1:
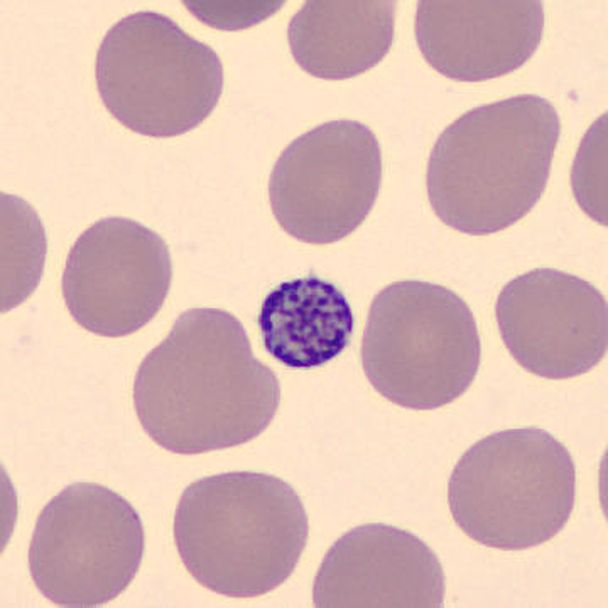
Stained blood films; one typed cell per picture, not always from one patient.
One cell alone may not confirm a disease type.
Giant platelet.
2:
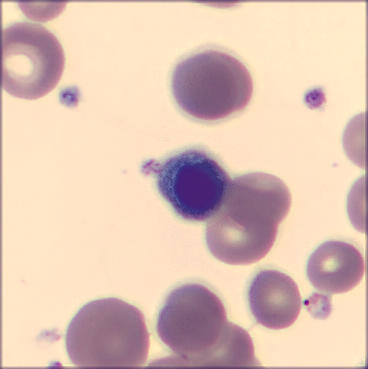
Erythroblast.
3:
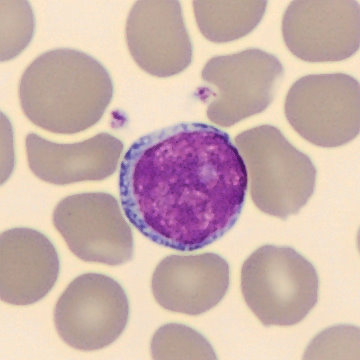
Chronic lymphocytic leukemia cell.
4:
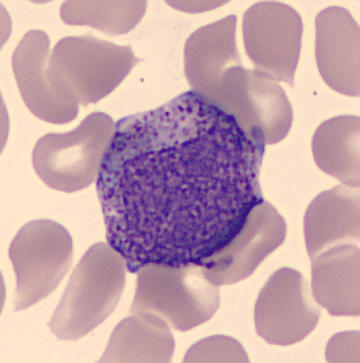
Promyelocyte.